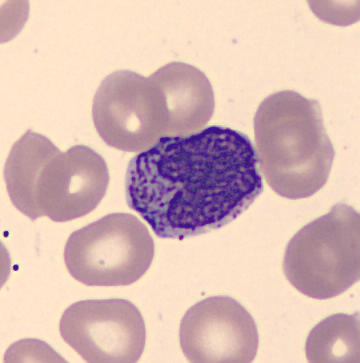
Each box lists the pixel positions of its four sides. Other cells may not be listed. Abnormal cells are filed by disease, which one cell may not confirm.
Peripheral blood smear.
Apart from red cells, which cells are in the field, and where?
Metamyelocyte: left=124, top=122, right=262, bottom=241